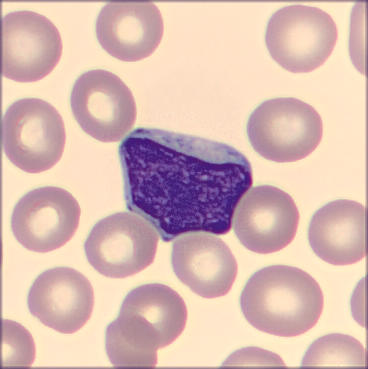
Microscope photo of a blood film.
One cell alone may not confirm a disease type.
Chronic lymphocytic leukemia cell.